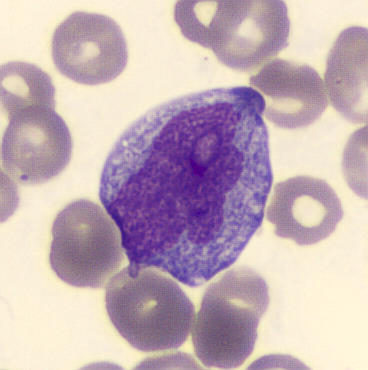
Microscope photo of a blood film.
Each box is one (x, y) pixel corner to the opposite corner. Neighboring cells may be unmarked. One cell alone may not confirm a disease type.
(96, 81) to (277, 288): monoblast